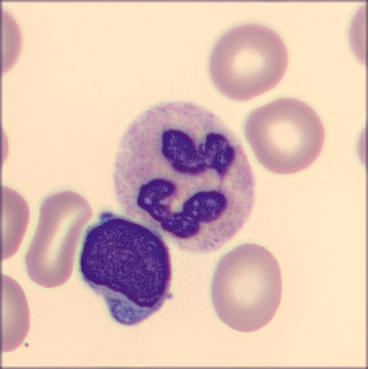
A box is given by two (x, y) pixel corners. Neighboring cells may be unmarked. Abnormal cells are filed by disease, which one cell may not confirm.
Stained blood film.
Lymphocyte: (69, 217)-(183, 299)
Neutrophil: (111, 100)-(254, 255)